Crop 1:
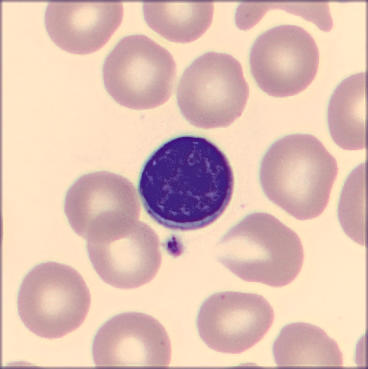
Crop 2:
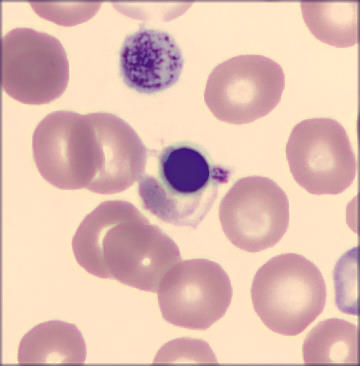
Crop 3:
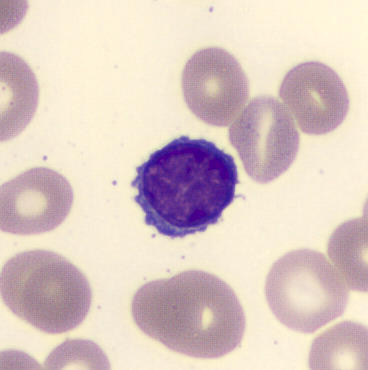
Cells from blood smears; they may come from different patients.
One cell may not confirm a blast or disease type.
Crop 1: chronic lymphocytic leukemia cell
Crop 2: erythroblast
Crop 3: lymphocyte